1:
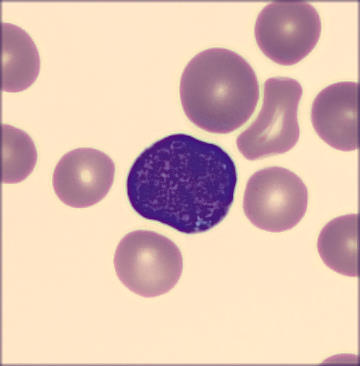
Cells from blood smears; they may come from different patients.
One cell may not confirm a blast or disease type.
Follicular lymphoma cell.
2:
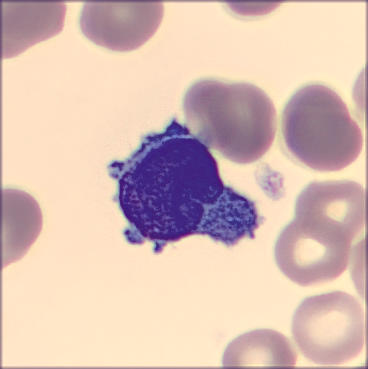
Acute promyelocytic leukemia (AML-M3) cell.
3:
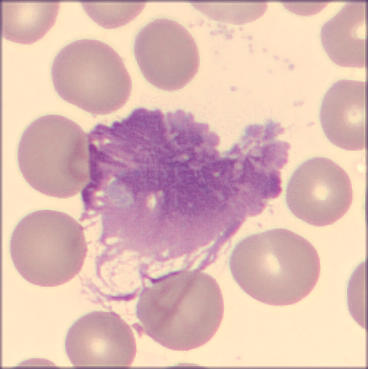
Lysed cell.